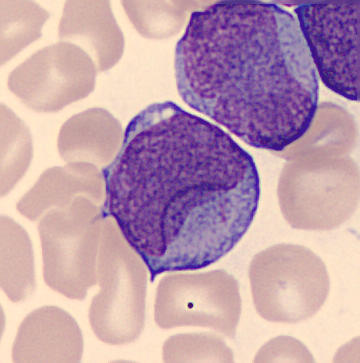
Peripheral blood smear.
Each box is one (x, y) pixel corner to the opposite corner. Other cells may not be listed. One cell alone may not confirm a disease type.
Monoblast: (100, 99) to (261, 275)
Monoblast: (172, 0) to (331, 155)